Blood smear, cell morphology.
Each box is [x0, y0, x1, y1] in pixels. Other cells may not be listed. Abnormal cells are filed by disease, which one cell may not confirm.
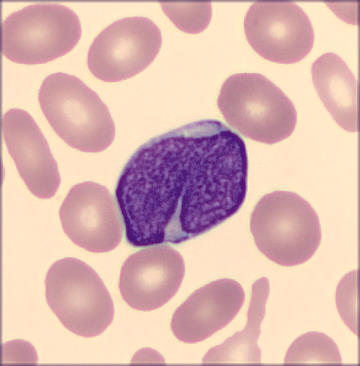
Lymphoblast: [114, 117, 250, 246]